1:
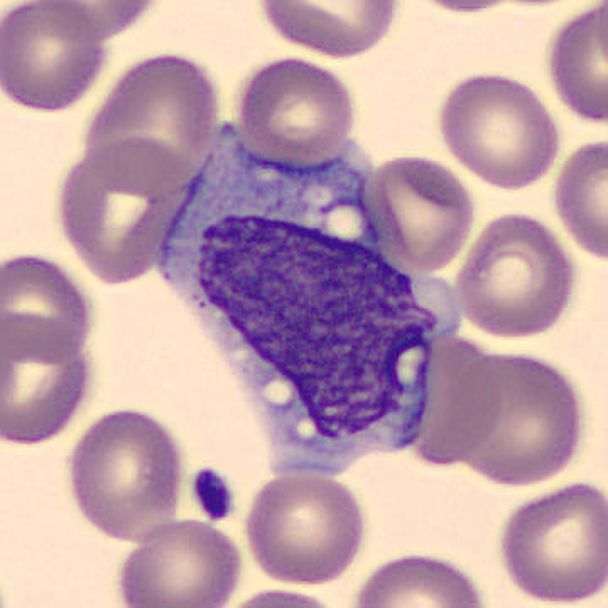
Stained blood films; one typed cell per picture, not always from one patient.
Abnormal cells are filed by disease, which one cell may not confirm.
Monocyte.
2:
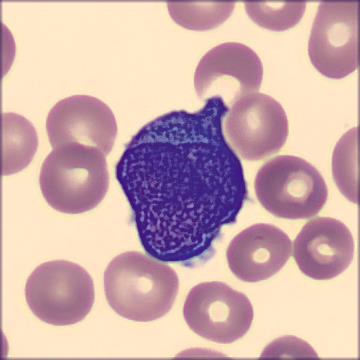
Acute promyelocytic leukemia (AML-M3) cell.
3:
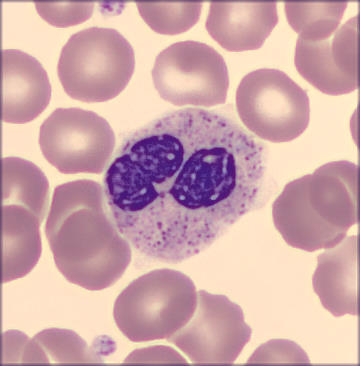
Neutrophil.
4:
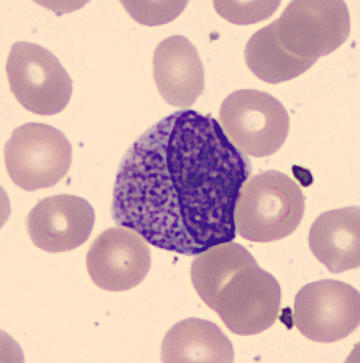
Metamyelocyte.
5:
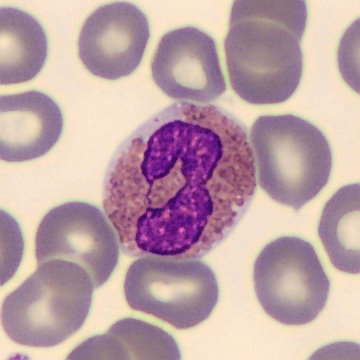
Eosinophil.
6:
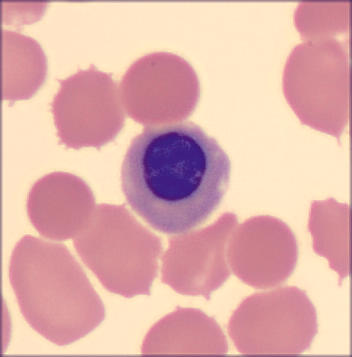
Erythroblast.
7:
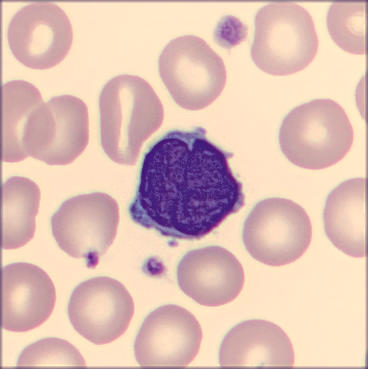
Sézary cell.
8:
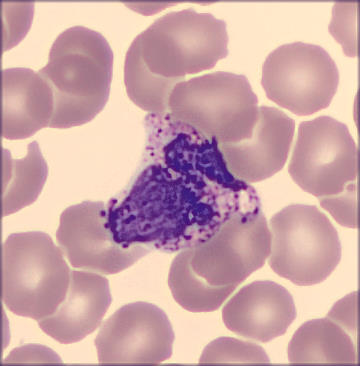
Basophil.